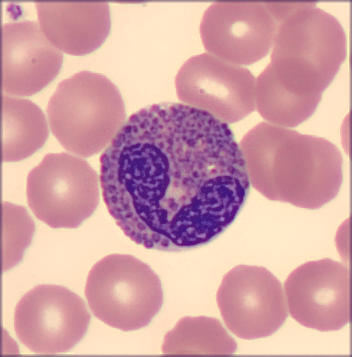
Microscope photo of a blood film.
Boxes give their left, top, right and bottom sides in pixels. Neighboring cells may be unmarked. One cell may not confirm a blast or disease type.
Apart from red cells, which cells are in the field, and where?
Eosinophil: left=98, top=100, right=250, bottom=252